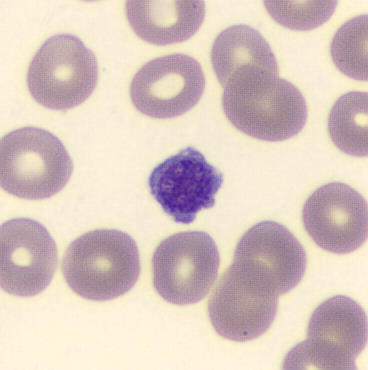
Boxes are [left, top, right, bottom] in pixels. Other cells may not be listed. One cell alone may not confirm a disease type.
Microscope photo of a blood film.
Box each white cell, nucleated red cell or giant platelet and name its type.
Giant platelet: [146, 146, 225, 224]